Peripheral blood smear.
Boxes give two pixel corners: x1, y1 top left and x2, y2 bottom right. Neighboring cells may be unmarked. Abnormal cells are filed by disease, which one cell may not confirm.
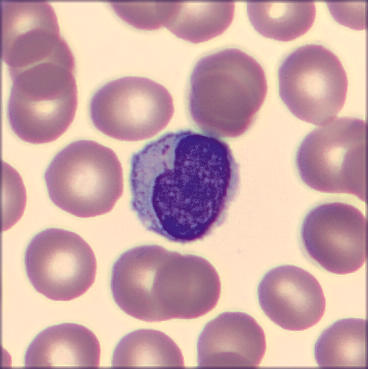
Large granular lymphocyte: x1=127 y1=128 x2=240 y2=242